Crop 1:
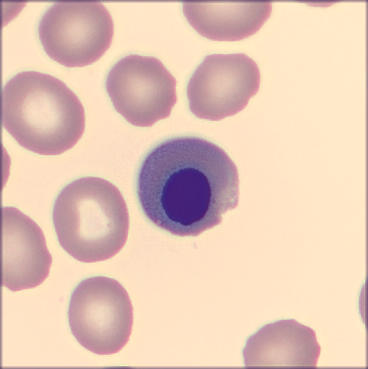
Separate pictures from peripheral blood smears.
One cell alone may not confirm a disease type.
Erythroblast.
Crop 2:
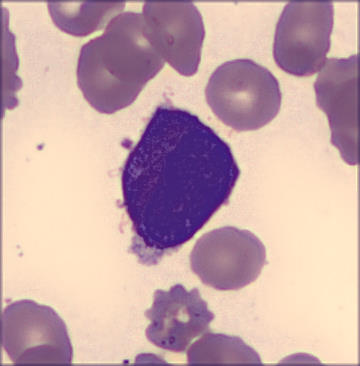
Acute promyelocytic leukemia (AML-M3) cell.